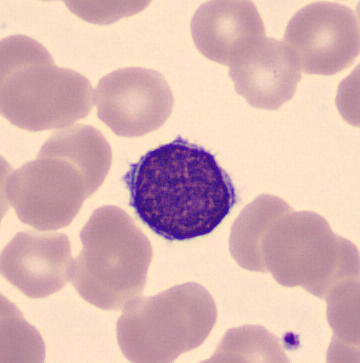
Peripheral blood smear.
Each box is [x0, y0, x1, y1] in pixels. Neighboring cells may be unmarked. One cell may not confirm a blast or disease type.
Marginal zone lymphoma cell: [124, 135, 237, 242]